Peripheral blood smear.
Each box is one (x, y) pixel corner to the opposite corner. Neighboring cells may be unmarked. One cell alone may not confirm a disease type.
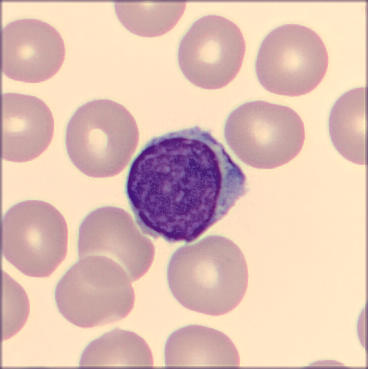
(125, 125) to (245, 243): chronic lymphocytic leukemia cell